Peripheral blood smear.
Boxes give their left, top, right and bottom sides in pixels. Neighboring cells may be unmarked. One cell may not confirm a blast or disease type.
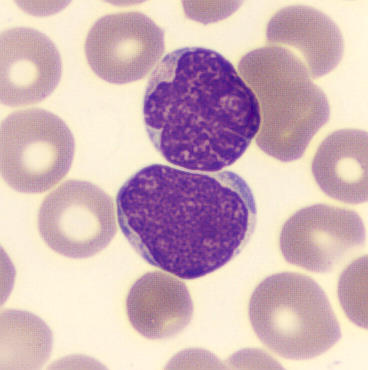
Undifferentiated blast: left=114, top=159, right=258, bottom=280
Undifferentiated blast: left=120, top=24, right=277, bottom=154